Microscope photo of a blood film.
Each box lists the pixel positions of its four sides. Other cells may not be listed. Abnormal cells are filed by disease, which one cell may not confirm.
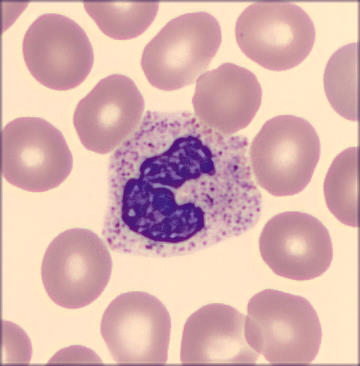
Neutrophil: left=102, top=105, right=260, bottom=258